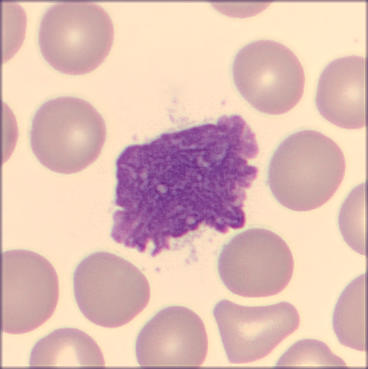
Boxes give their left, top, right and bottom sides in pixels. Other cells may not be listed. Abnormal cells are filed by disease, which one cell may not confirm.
Stained blood film.
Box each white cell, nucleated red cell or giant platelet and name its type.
Lysed cell: left=107, top=117, right=257, bottom=258